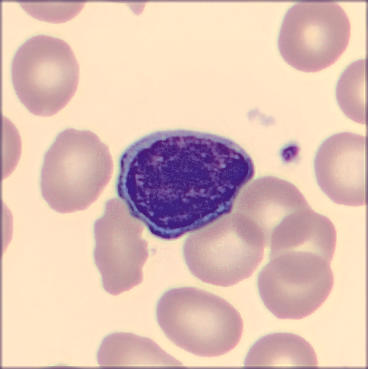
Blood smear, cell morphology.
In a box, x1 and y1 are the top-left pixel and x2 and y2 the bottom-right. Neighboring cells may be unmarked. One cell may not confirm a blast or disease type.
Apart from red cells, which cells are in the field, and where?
Chronic lymphocytic leukemia cell: x1=116 y1=126 x2=252 y2=240